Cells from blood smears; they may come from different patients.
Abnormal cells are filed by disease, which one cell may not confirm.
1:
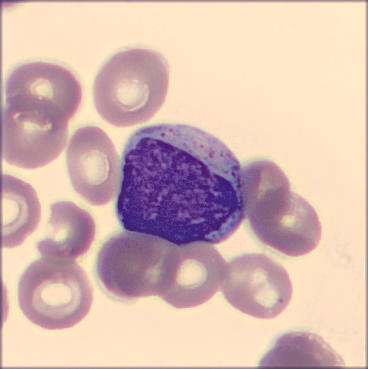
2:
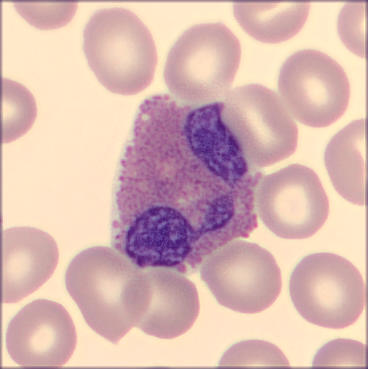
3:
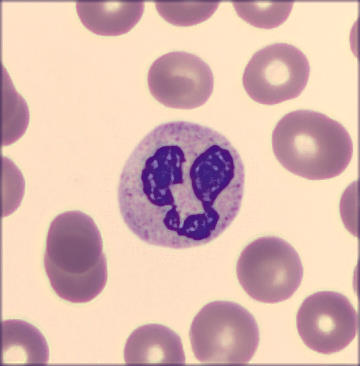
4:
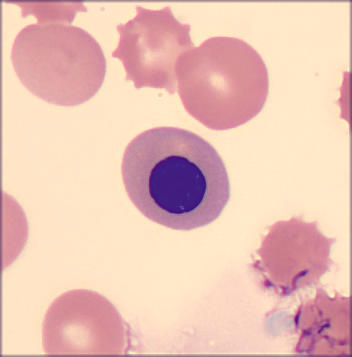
1: myeloblast
2: eosinophil
3: neutrophil
4: erythroblast